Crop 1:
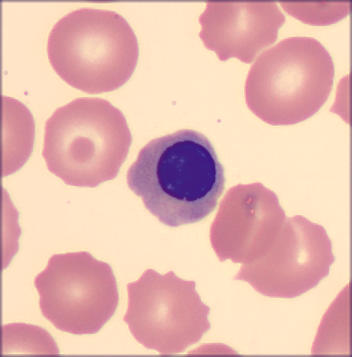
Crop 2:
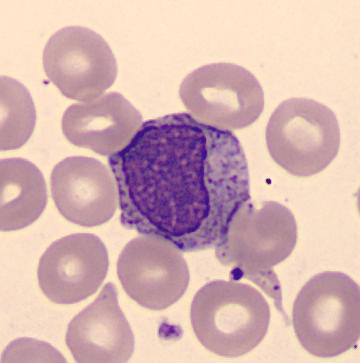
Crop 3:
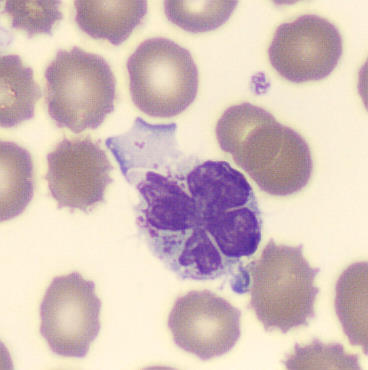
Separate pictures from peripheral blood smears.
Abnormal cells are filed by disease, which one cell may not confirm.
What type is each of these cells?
Crop 1: erythroblast
Crop 2: myelocyte
Crop 3: large granular lymphocyte